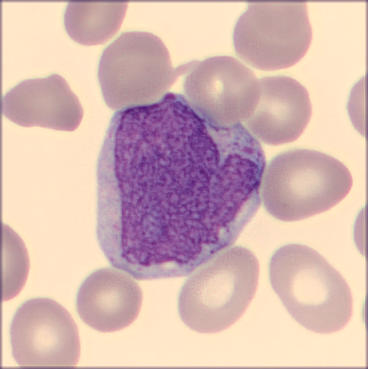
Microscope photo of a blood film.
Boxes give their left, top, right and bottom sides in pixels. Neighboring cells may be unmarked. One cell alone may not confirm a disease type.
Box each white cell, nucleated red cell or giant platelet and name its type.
Acute promyelocytic leukemia (AML-M3) cell: left=94, top=89, right=265, bottom=281